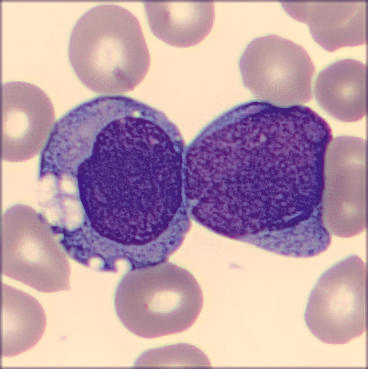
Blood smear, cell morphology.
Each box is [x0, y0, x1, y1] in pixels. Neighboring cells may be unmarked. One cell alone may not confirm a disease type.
[36, 93, 190, 274]: myeloblast
[184, 97, 332, 260]: myeloblast